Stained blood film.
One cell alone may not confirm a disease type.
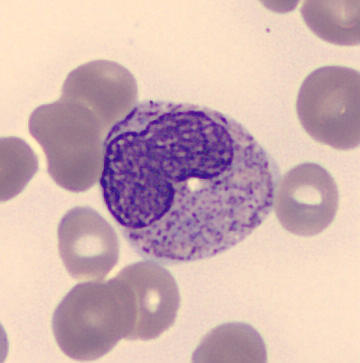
Cell type: metamyelocyte.